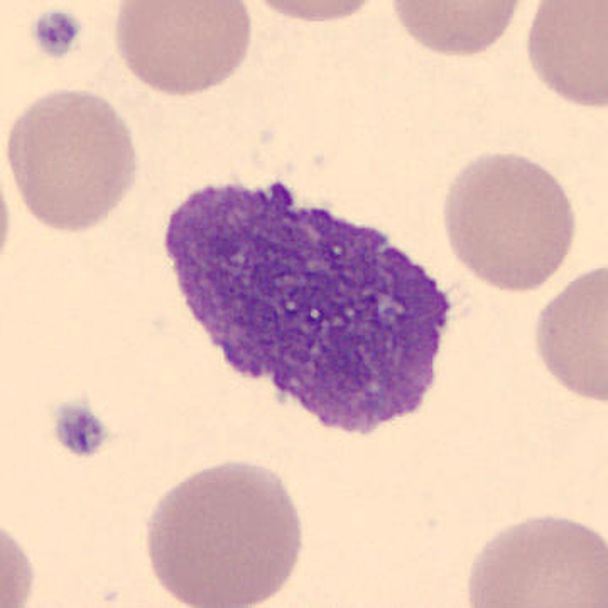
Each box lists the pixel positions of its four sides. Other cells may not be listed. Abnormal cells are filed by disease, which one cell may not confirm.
Stained blood film.
Lysed cell: left=161, top=180, right=451, bottom=436